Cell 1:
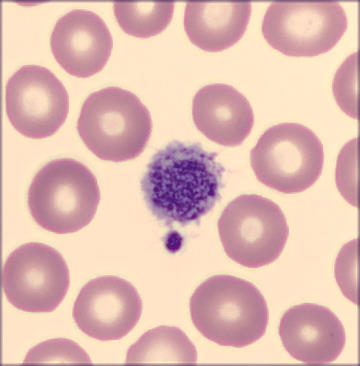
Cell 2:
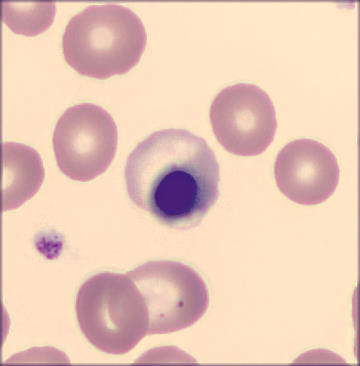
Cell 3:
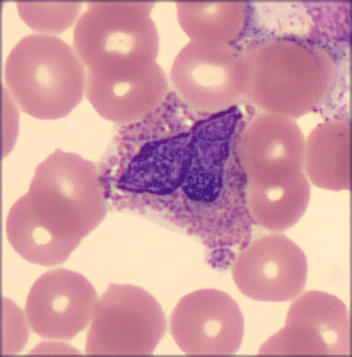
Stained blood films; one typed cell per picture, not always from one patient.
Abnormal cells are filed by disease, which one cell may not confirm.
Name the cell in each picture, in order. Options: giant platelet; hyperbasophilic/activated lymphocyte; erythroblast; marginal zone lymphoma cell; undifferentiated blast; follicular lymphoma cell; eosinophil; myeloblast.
Cell 1: giant platelet
Cell 2: erythroblast
Cell 3: eosinophil